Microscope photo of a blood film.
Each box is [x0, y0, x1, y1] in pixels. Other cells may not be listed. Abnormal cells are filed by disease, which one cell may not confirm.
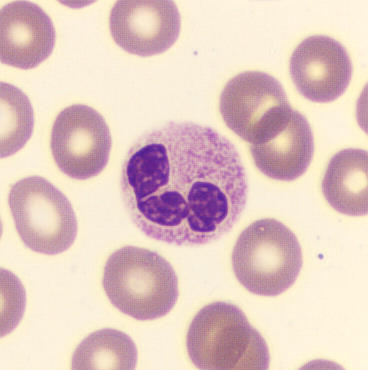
[119, 119, 250, 248]: neutrophil